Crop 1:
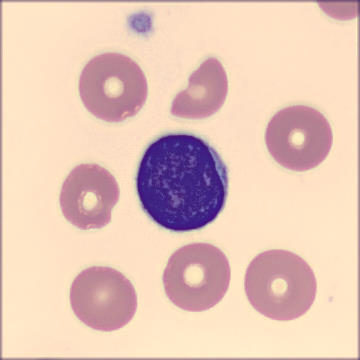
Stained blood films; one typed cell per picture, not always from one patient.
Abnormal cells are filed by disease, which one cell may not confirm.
Lymphoblast.
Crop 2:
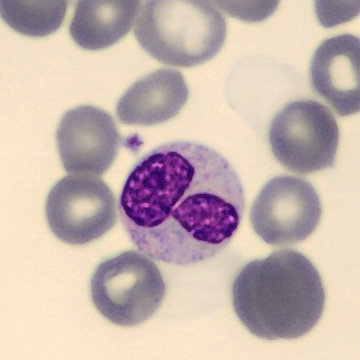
Neutrophil.